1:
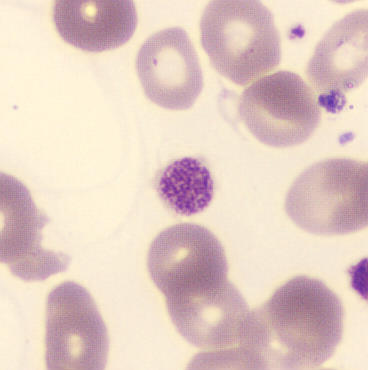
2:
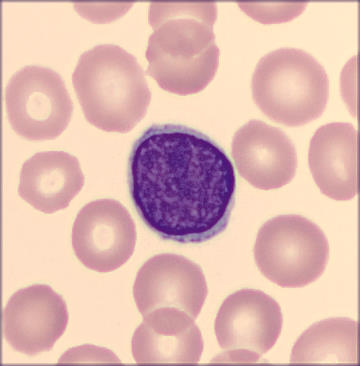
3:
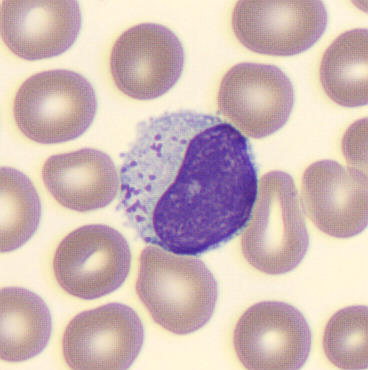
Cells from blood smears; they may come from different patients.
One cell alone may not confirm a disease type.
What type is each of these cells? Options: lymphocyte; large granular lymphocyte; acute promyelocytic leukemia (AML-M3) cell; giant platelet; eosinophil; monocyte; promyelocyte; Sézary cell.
1: giant platelet
2: lymphocyte
3: large granular lymphocyte